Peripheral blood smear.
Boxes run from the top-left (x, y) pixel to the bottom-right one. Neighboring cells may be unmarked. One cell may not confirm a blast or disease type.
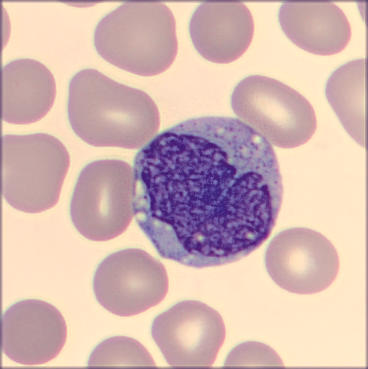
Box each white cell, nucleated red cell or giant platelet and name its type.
Monocyte: (130, 115) to (284, 270)